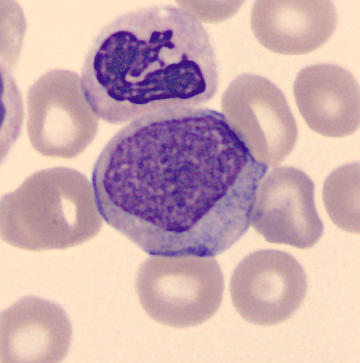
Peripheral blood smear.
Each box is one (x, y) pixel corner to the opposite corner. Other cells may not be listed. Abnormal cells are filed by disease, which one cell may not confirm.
Myelocyte: (89, 102) to (263, 257)